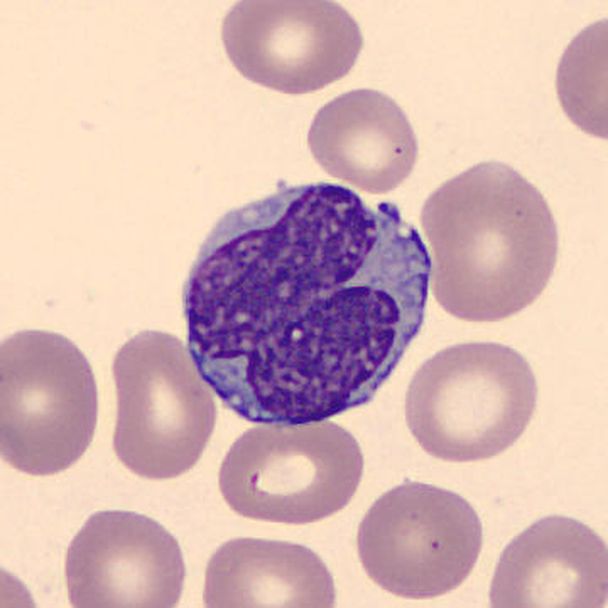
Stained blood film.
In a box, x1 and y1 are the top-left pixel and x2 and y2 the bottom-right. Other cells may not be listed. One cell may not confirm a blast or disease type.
Monoblast: x1=180 y1=176 x2=433 y2=427